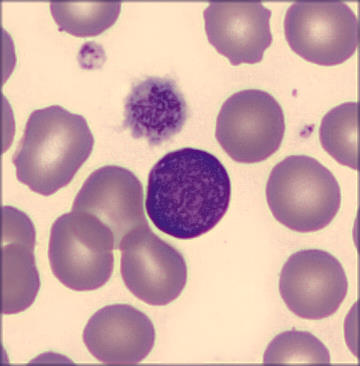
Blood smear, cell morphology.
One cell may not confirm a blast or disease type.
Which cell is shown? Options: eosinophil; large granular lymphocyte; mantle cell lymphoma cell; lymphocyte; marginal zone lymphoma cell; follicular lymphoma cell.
Follicular lymphoma cell.